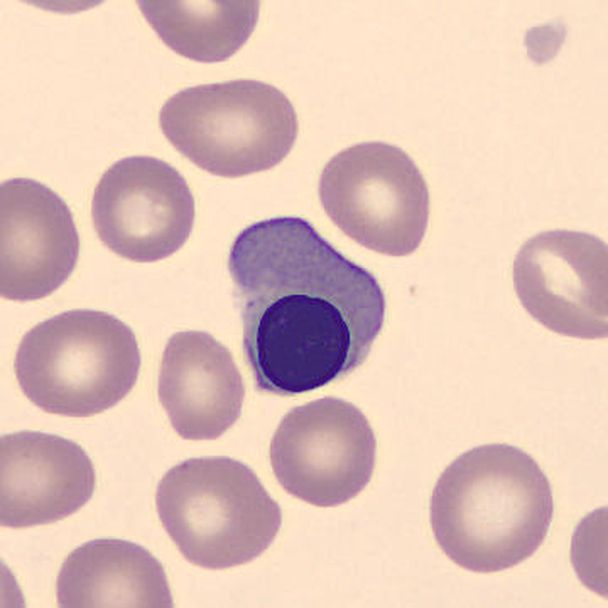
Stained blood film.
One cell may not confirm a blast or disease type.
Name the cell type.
This is an erythroblast.